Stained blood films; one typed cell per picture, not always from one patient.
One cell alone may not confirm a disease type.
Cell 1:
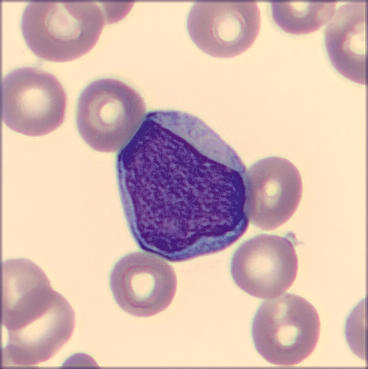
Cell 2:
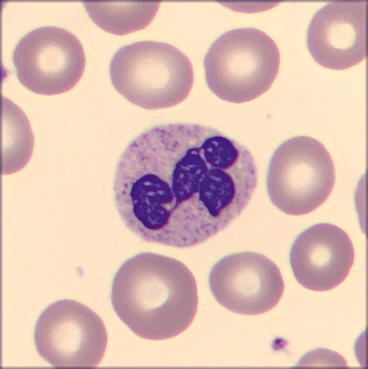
Cell 1: myeloblast
Cell 2: neutrophil